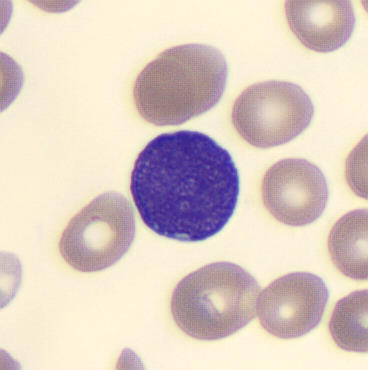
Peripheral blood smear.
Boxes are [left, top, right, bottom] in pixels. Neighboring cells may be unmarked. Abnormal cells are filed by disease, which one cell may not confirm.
Undifferentiated blast: [128, 126, 244, 244]